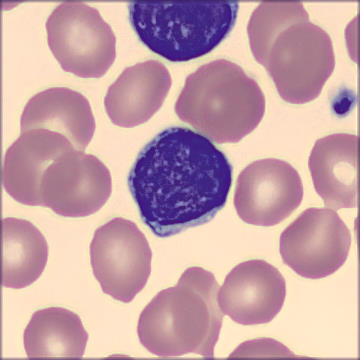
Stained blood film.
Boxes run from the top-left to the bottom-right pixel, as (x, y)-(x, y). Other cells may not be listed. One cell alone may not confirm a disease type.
Chronic lymphocytic leukemia cell: (127, 124)-(234, 238)